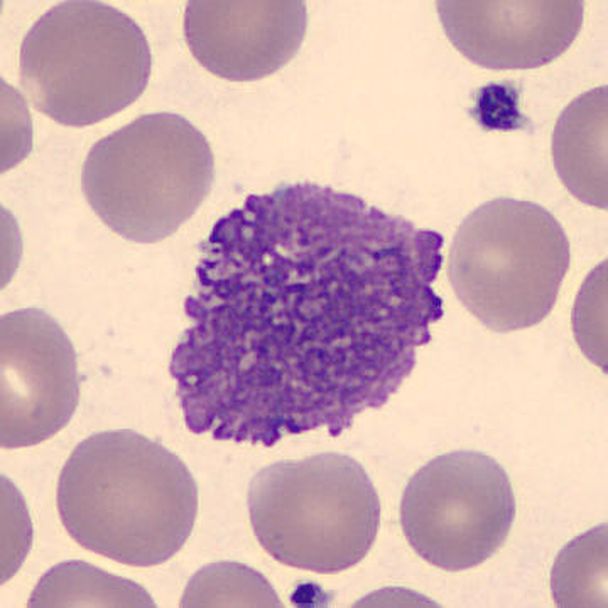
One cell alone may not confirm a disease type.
Microscope photo of a blood film.
This is a lysed cell.